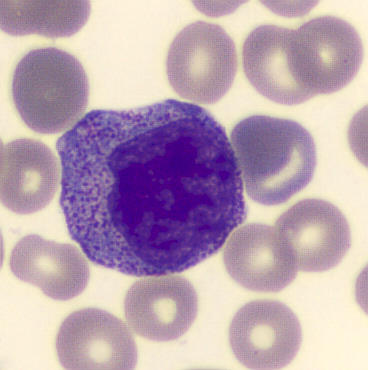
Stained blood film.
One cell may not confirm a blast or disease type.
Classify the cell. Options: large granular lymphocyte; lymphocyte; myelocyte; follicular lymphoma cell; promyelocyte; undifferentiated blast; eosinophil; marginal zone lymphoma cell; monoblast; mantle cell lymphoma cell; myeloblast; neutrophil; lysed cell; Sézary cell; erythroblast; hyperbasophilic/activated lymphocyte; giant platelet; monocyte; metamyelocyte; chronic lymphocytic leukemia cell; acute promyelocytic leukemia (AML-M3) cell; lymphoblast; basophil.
Promyelocyte.